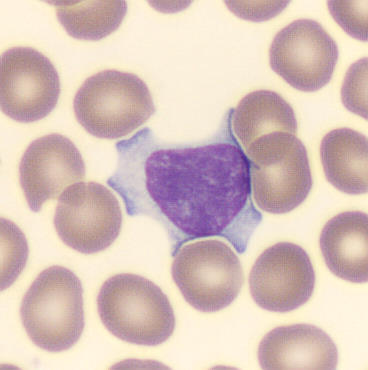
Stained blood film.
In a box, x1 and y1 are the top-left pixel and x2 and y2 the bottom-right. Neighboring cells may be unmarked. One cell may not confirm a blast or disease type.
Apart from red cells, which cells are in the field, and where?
Hyperbasophilic/activated lymphocyte: x1=106 y1=123 x2=262 y2=259